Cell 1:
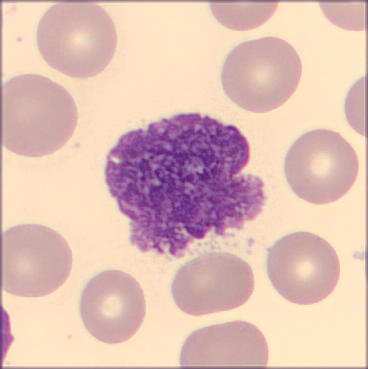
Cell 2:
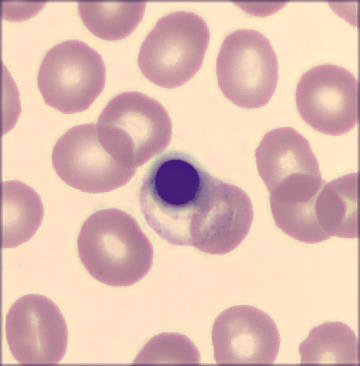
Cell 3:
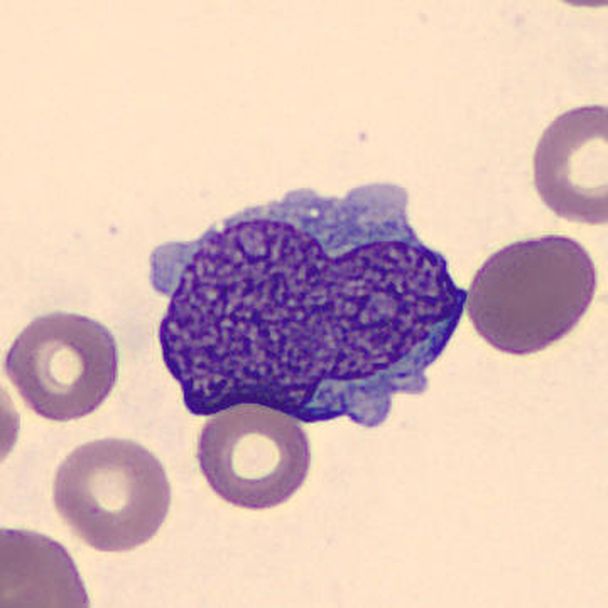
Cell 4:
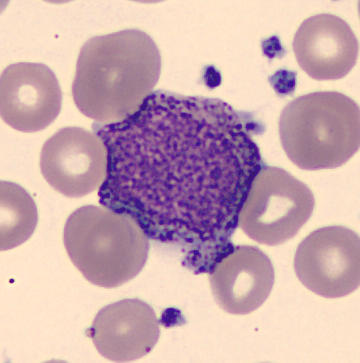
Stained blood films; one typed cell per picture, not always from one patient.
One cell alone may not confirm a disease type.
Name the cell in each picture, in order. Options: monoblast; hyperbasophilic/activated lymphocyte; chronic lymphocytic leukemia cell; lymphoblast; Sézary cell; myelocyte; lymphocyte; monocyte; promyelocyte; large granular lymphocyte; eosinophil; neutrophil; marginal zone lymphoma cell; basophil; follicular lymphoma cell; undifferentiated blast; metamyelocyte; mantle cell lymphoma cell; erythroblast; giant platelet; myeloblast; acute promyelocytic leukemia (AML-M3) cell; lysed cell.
Cell 1: lysed cell
Cell 2: erythroblast
Cell 3: myeloblast
Cell 4: promyelocyte